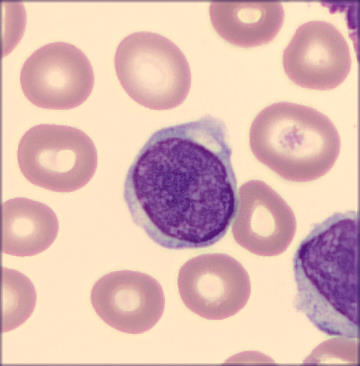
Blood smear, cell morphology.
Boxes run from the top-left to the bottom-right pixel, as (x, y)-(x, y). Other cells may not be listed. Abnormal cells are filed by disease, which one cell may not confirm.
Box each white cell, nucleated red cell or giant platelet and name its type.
Chronic lymphocytic leukemia cell: (123, 118)-(238, 251)
Chronic lymphocytic leukemia cell: (276, 205)-(347, 326)